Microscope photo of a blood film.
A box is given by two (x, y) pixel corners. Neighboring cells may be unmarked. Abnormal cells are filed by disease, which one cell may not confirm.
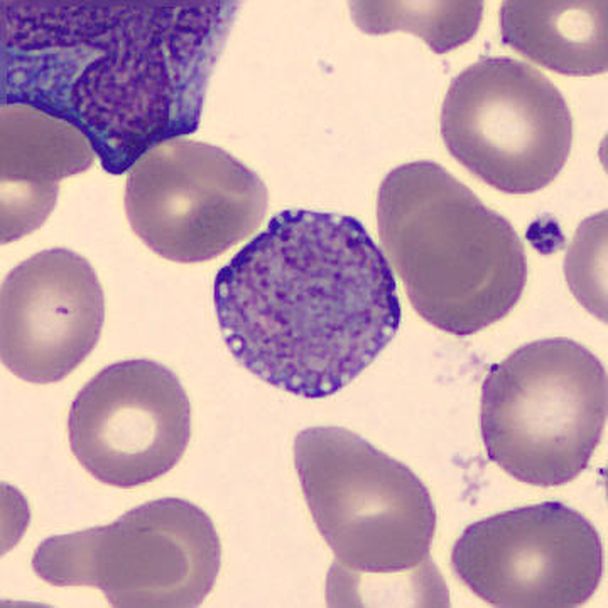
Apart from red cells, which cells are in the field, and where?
Lymphocyte: (0, 1)-(251, 177)
Giant platelet: (212, 205)-(401, 400)